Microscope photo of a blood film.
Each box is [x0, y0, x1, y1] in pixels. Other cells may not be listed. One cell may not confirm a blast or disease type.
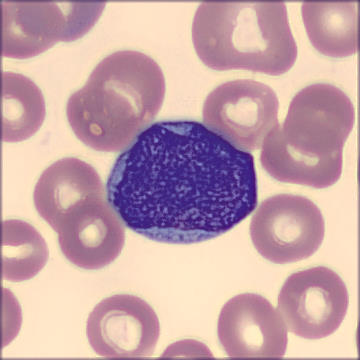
Undifferentiated blast: [104, 117, 259, 248]